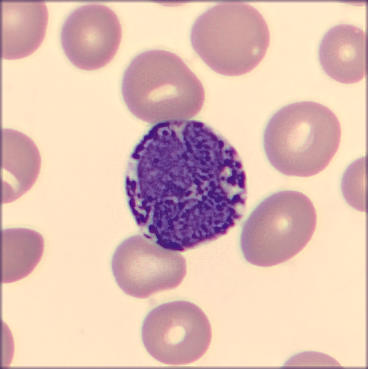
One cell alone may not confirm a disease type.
Microscope photo of a blood film.
Basophil.